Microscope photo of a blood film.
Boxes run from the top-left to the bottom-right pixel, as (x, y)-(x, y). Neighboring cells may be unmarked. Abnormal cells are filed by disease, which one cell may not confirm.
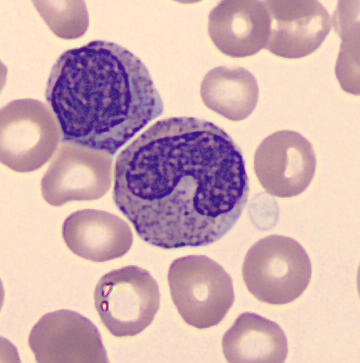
Metamyelocyte: (44, 38)-(162, 155)
Metamyelocyte: (111, 114)-(250, 252)